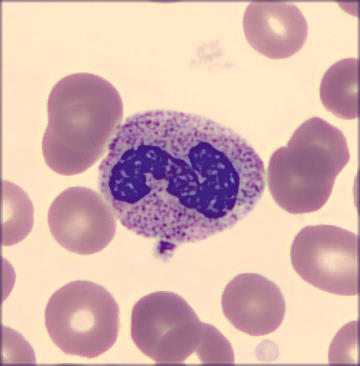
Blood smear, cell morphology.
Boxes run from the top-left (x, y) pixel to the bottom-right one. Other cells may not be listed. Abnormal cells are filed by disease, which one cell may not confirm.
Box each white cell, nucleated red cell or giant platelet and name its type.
Neutrophil: (97, 105) to (264, 244)